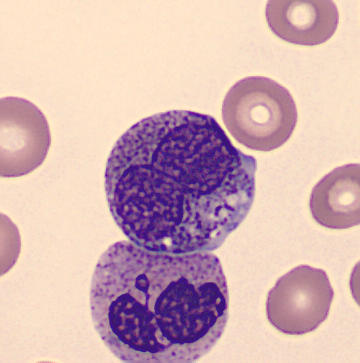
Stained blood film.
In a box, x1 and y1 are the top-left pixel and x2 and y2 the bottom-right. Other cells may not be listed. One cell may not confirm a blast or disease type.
x1=101 y1=104 x2=256 y2=258: metamyelocyte